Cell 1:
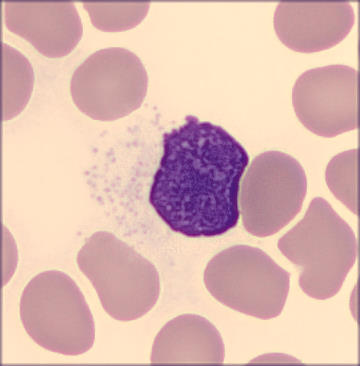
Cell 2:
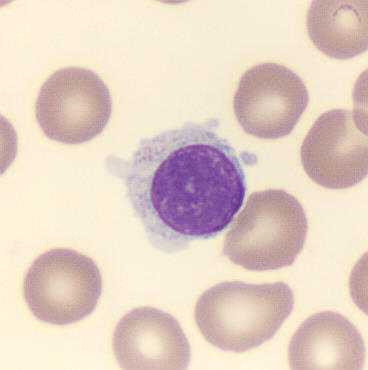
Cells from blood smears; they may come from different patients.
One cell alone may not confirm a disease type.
Cell 1: lysed cell
Cell 2: large granular lymphocyte